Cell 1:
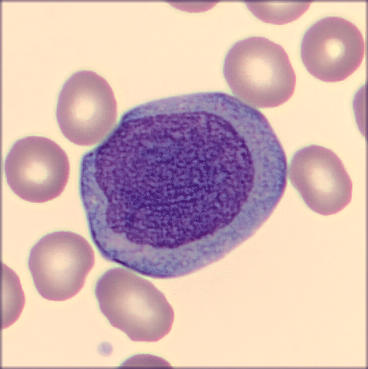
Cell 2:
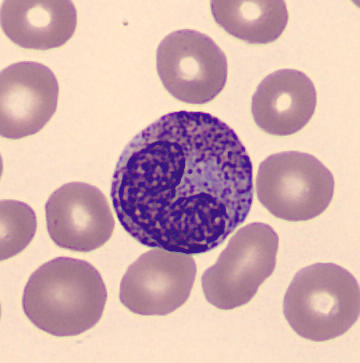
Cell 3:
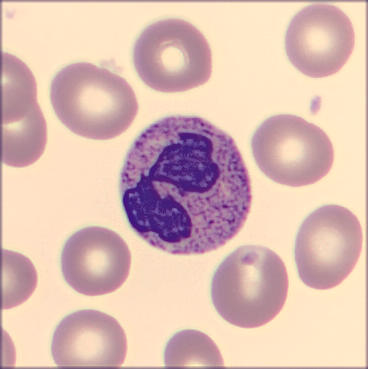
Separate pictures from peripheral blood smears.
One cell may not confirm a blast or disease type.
Cell 1: monoblast
Cell 2: metamyelocyte
Cell 3: neutrophil